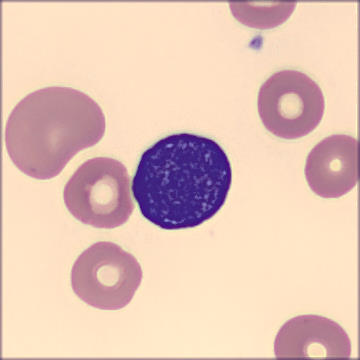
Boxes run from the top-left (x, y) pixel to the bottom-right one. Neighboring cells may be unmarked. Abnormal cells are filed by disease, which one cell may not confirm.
Microscope photo of a blood film.
Lymphoblast: (130, 129) to (233, 231)